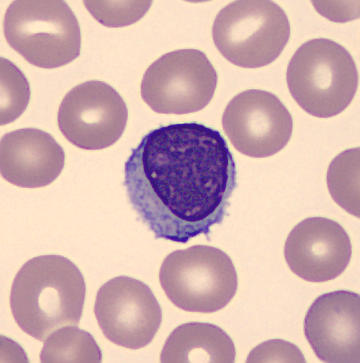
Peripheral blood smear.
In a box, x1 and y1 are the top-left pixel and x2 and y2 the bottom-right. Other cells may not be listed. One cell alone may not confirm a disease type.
Large granular lymphocyte: x1=123 y1=121 x2=237 y2=244